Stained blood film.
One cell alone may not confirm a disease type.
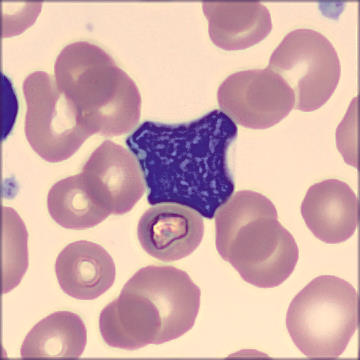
Lymphoblast.